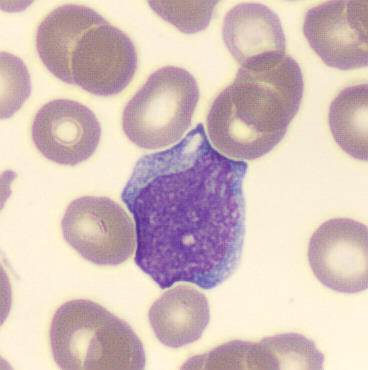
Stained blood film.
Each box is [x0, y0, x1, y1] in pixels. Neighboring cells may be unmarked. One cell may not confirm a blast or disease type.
Undifferentiated blast: [116, 124, 255, 296]